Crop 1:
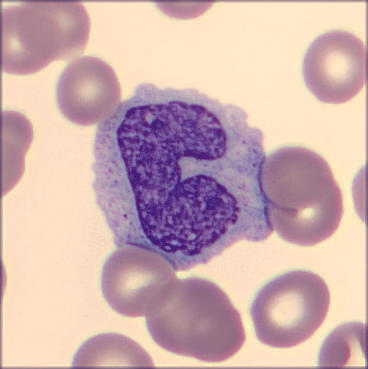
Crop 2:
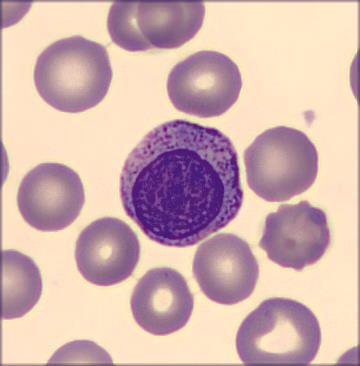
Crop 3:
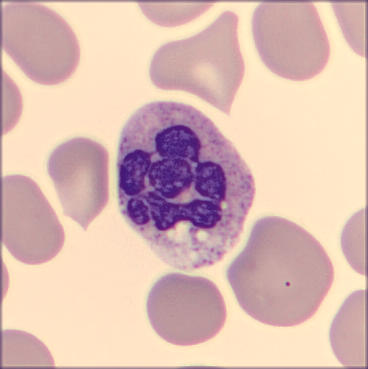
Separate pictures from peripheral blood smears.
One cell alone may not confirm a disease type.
Crop 1: monocyte
Crop 2: myelocyte
Crop 3: neutrophil